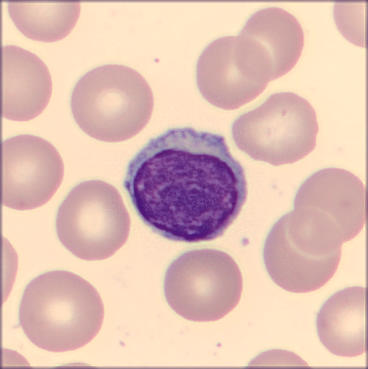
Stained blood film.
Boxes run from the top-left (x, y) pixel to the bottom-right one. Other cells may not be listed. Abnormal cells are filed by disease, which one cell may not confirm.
Lymphocyte: (123, 124) to (247, 243)